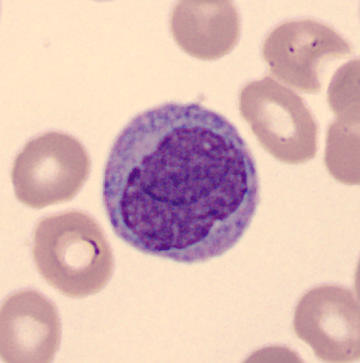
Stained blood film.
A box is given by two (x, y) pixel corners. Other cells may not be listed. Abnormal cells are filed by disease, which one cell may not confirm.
Monoblast: (100, 100)-(262, 265)